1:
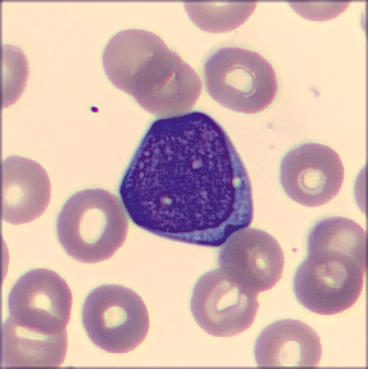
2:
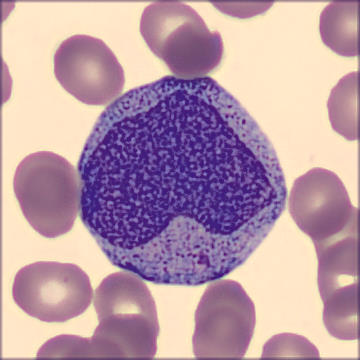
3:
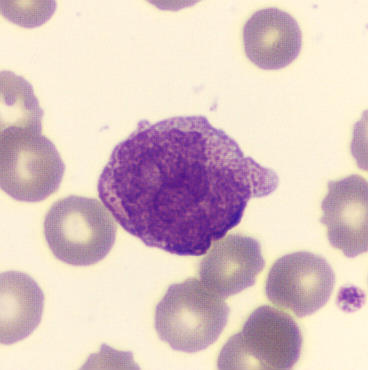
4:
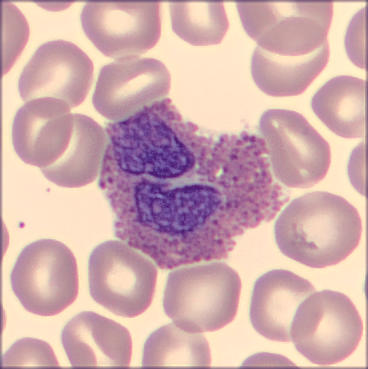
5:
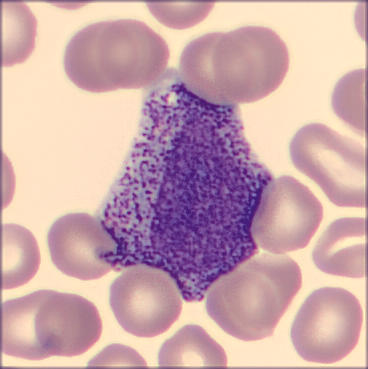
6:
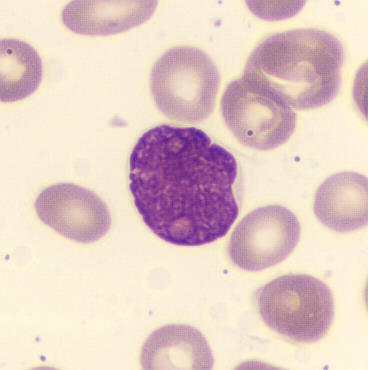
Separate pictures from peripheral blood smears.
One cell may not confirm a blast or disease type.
1: undifferentiated blast
2: acute promyelocytic leukemia (AML-M3) cell
3: acute promyelocytic leukemia (AML-M3) cell
4: eosinophil
5: myelocyte
6: lymphoblast